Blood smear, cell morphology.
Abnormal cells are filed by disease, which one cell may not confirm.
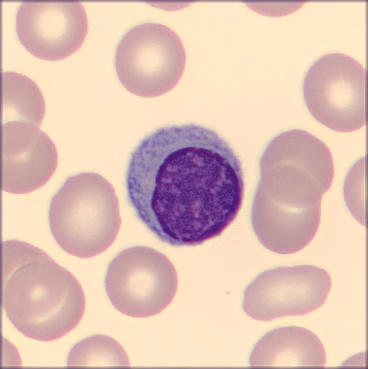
The cell is a lymphocyte.